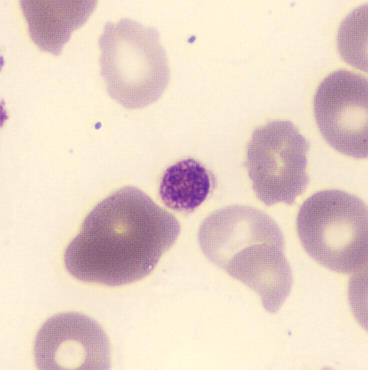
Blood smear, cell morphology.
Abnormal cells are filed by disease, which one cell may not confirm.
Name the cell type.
This is a giant platelet.